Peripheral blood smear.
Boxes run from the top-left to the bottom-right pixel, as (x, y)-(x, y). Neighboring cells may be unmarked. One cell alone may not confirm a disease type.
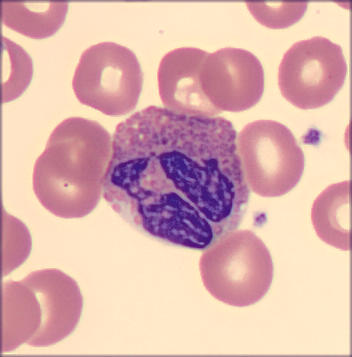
Eosinophil: (99, 102)-(250, 250)